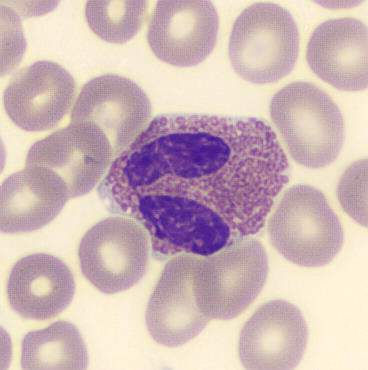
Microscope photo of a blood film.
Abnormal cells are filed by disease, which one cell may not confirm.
Classified as an eosinophil.